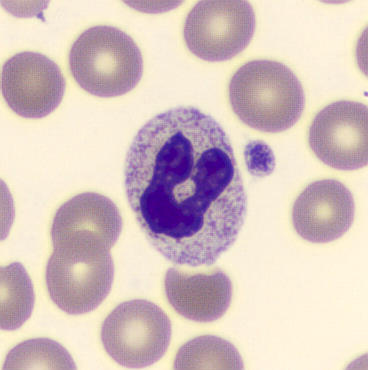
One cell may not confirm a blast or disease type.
Microscope photo of a blood film.
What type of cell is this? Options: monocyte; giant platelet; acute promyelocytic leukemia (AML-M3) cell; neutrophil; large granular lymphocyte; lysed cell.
The cell is a neutrophil.